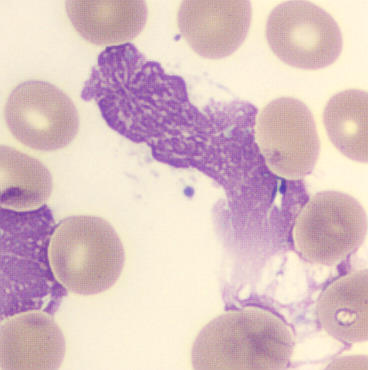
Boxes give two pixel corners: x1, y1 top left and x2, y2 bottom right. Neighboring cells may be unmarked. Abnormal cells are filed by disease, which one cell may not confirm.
Microscope photo of a blood film.
x1=68 y1=38 x2=298 y2=263: lysed cell